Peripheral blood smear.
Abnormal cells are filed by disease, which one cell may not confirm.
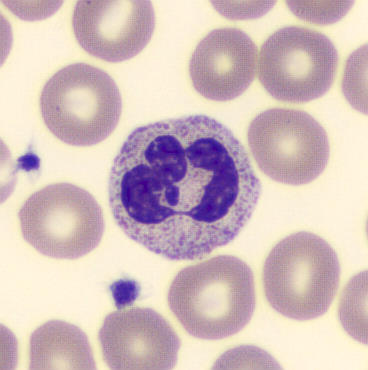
Neutrophil.